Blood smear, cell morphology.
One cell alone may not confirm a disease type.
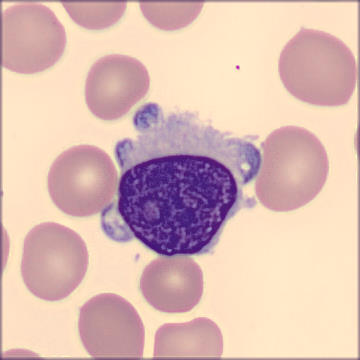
This is a mantle cell lymphoma cell.